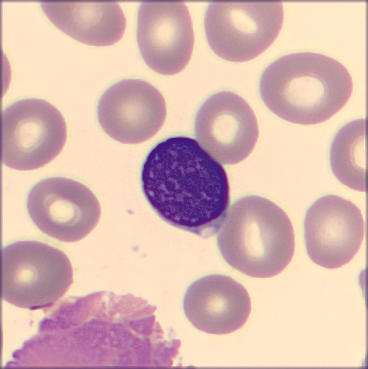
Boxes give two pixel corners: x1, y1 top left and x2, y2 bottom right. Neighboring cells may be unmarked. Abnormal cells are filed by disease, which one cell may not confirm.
Stained blood film.
Lysed cell: x1=18 y1=287 x2=202 y2=369
Lymphoblast: x1=138 y1=134 x2=230 y2=239